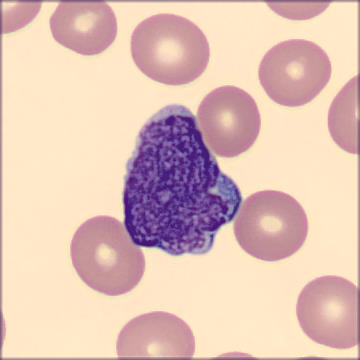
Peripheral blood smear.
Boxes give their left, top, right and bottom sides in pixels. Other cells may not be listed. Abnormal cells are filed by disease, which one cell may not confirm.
Undifferentiated blast: left=121, top=105, right=242, bottom=258